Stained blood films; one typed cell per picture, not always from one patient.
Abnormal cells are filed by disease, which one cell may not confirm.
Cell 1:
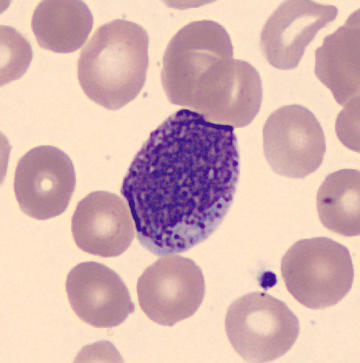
Metamyelocyte.
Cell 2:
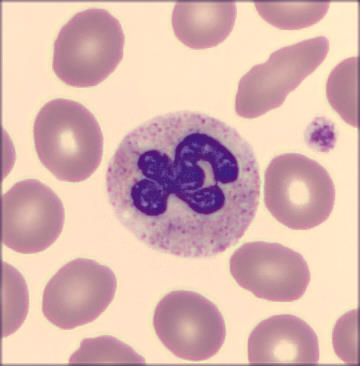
Neutrophil.
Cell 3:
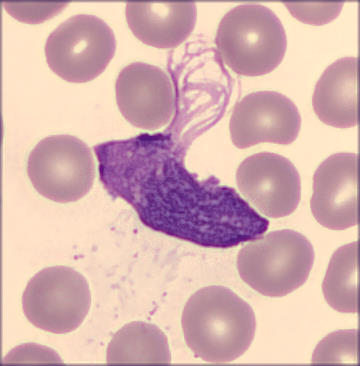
Lysed cell.
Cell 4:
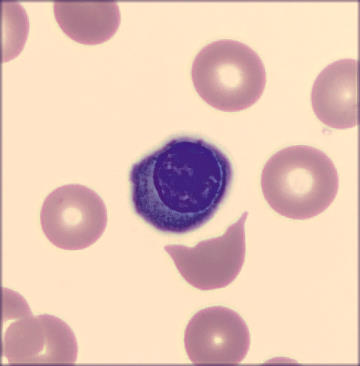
Erythroblast.
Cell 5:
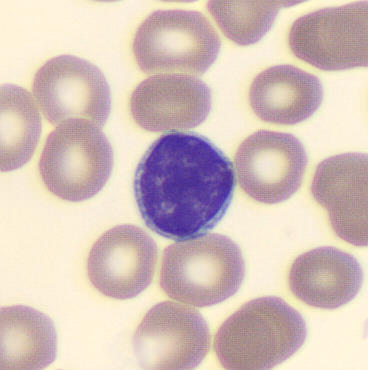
Chronic lymphocytic leukemia cell.
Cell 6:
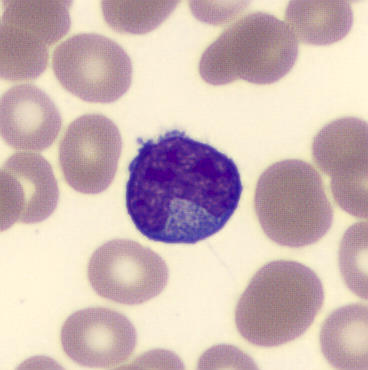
Hyperbasophilic/activated lymphocyte.
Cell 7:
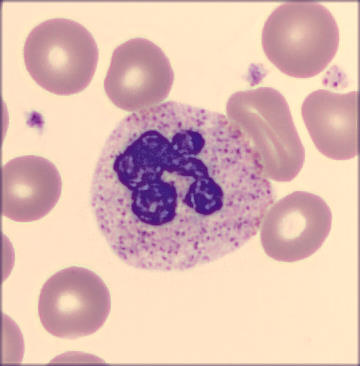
Neutrophil.
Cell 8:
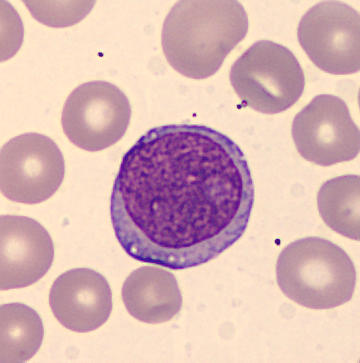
Myeloblast.